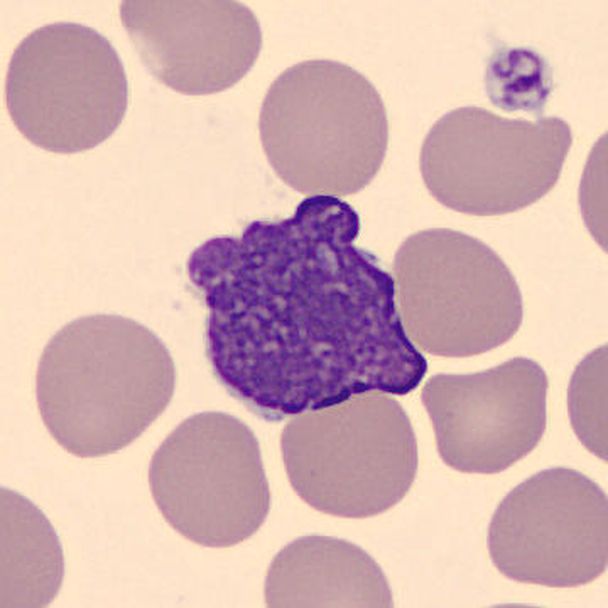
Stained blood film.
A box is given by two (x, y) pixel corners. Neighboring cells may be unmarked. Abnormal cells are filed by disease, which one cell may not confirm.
(184, 194)-(424, 427): lysed cell